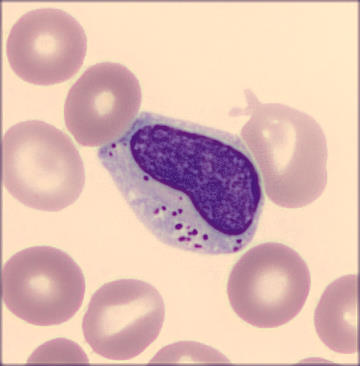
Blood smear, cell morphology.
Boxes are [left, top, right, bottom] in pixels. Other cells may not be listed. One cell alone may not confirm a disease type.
Large granular lymphocyte: [97, 110, 264, 257]